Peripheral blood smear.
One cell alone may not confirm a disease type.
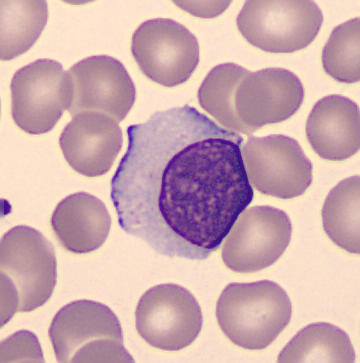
This is a hyperbasophilic/activated lymphocyte.